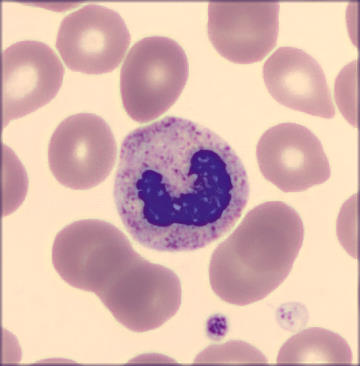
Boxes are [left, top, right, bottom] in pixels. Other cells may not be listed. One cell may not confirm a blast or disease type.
Stained blood film.
Neutrophil: [112, 116, 249, 254]